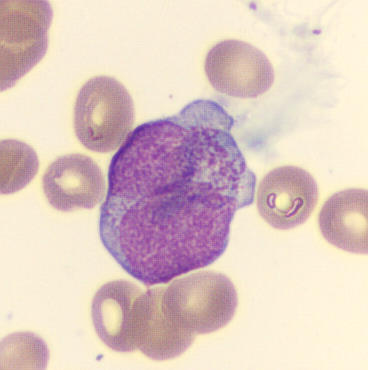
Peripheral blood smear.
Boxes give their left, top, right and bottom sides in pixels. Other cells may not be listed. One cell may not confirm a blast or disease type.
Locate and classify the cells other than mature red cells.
Acute promyelocytic leukemia (AML-M3) cell: left=95, top=98, right=254, bottom=287